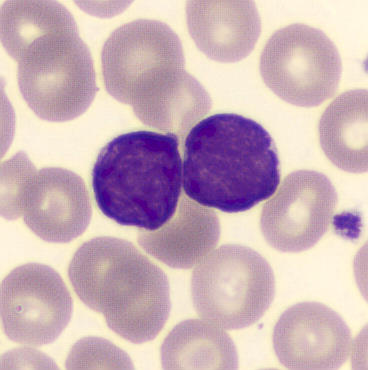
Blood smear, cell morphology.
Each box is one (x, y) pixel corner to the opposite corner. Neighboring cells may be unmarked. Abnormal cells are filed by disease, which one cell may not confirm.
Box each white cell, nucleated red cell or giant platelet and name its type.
Follicular lymphoma cell: (75, 97) to (172, 259)
Follicular lymphoma cell: (182, 108) to (280, 213)